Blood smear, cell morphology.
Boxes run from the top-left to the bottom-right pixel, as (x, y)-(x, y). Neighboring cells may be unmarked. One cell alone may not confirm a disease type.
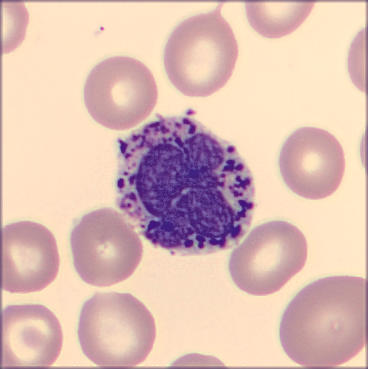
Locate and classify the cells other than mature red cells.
Basophil: (111, 113)-(255, 259)